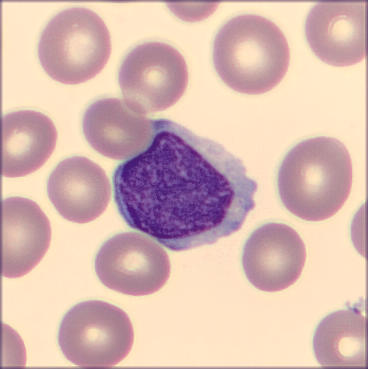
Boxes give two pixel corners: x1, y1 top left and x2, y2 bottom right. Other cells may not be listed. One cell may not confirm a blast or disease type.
Microscope photo of a blood film.
Lymphocyte: x1=109 y1=118 x2=254 y2=252